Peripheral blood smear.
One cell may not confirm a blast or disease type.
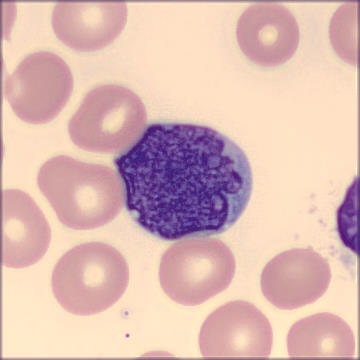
Cell type: undifferentiated blast.